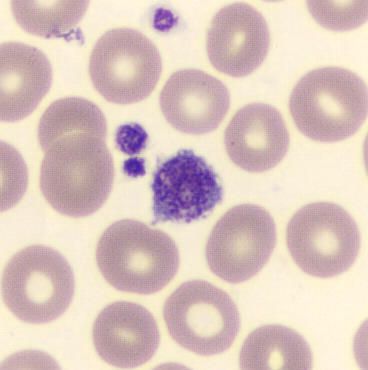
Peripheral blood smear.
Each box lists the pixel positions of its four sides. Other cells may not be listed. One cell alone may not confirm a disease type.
Giant platelet: left=150, top=147, right=223, bottom=224